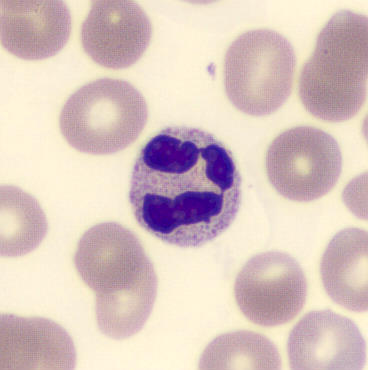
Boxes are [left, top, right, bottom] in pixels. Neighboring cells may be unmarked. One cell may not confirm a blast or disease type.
Microscope photo of a blood film.
Neutrophil: [127, 123, 244, 250]